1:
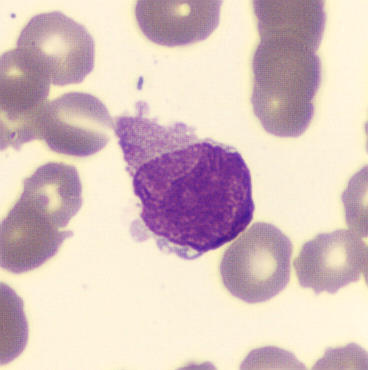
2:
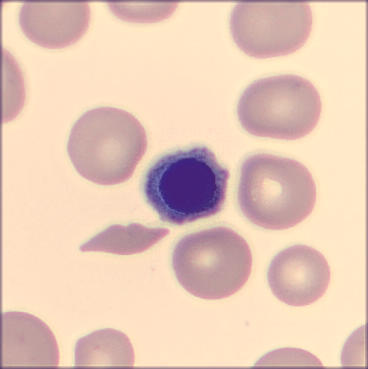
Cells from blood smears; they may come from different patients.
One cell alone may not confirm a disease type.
1: acute promyelocytic leukemia (AML-M3) cell
2: erythroblast